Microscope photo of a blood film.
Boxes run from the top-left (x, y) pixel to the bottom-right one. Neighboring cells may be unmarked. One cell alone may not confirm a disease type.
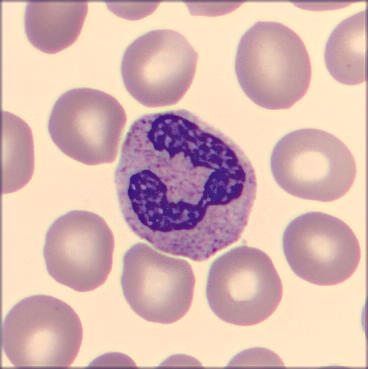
Neutrophil: (114, 108) to (257, 263)